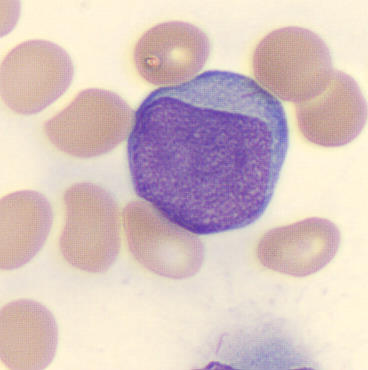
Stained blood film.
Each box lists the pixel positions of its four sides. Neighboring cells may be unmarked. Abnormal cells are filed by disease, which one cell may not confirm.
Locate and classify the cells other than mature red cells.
Myeloblast: left=124, top=66, right=293, bottom=238
Myeloblast: left=170, top=315, right=335, bottom=369